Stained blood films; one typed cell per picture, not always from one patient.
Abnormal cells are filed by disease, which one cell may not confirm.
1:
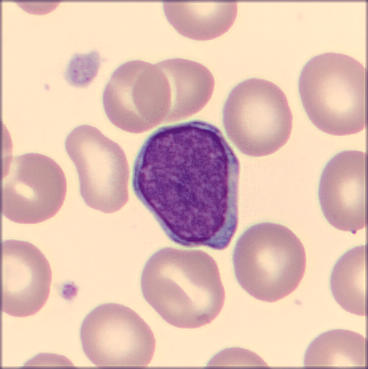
Lymphocyte.
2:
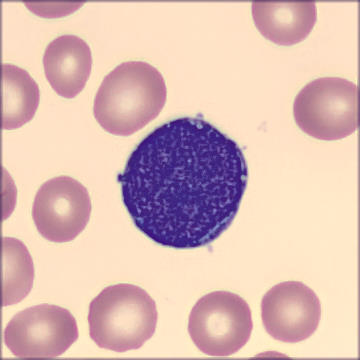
Acute promyelocytic leukemia (AML-M3) cell.
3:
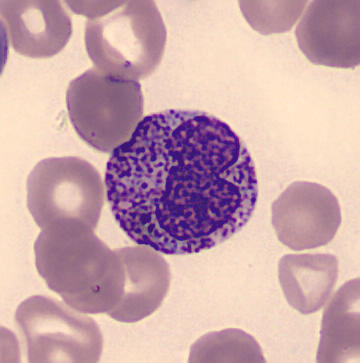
Metamyelocyte.
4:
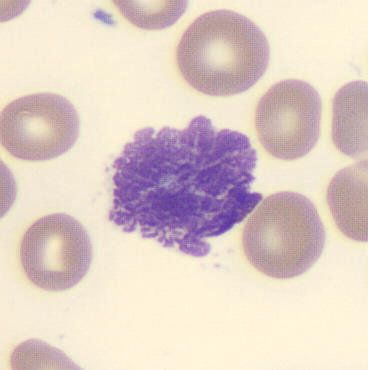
Lysed cell.
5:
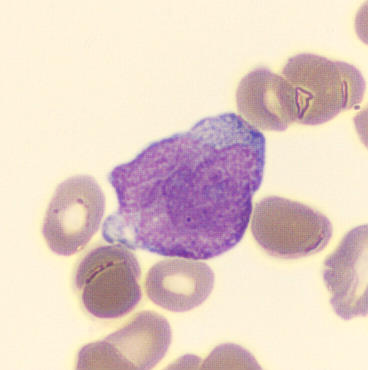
Acute promyelocytic leukemia (AML-M3) cell.
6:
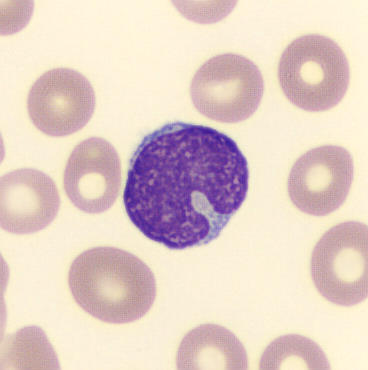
Mantle cell lymphoma cell.